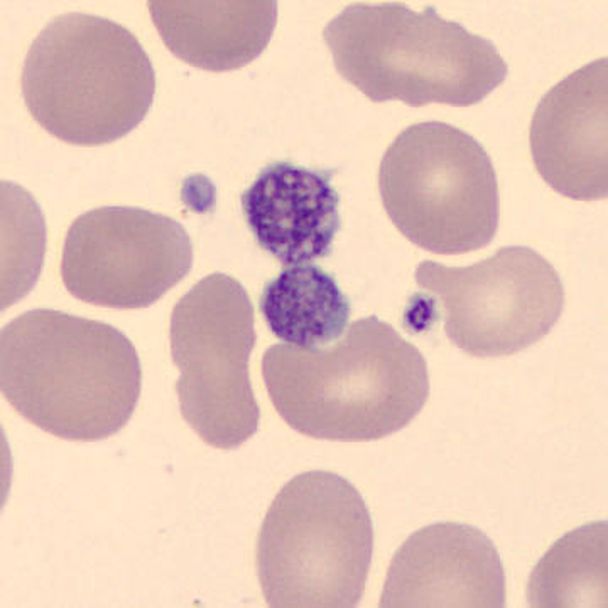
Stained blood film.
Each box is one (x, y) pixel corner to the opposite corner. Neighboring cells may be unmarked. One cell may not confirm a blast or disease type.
(239, 162) to (340, 271): giant platelet
(256, 264) to (354, 348): giant platelet